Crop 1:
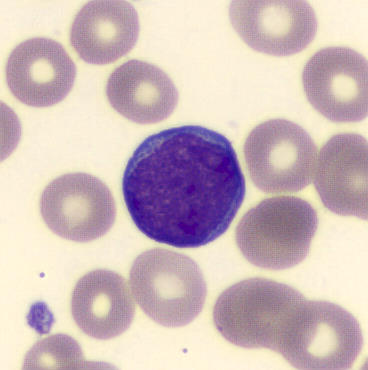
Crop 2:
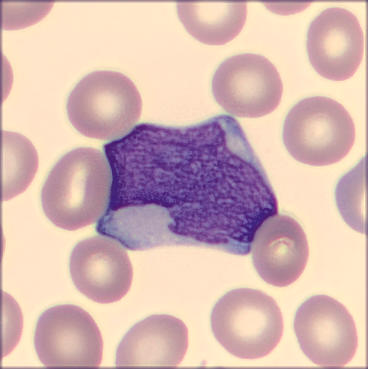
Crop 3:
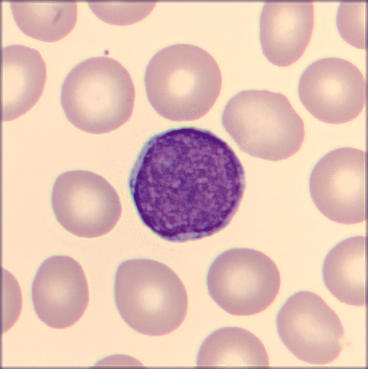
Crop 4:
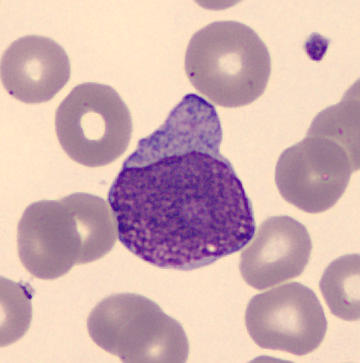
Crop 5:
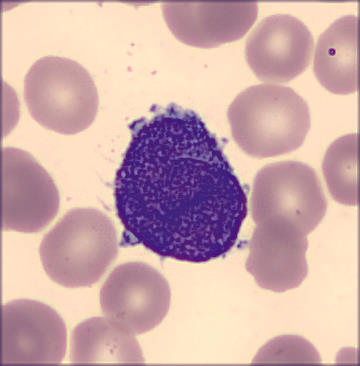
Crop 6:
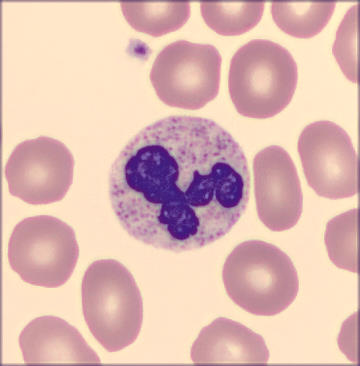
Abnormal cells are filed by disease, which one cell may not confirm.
Stained blood films; one typed cell per picture, not always from one patient.
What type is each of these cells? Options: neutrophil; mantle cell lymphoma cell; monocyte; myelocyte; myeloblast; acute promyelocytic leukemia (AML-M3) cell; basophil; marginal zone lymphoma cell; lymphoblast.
Crop 1: myeloblast
Crop 2: myeloblast
Crop 3: marginal zone lymphoma cell
Crop 4: myeloblast
Crop 5: acute promyelocytic leukemia (AML-M3) cell
Crop 6: neutrophil